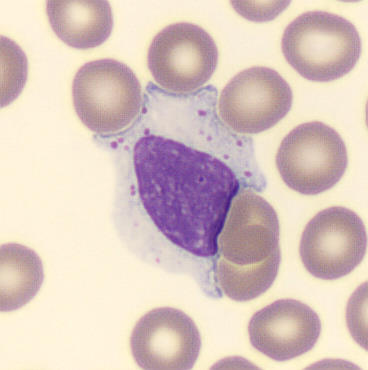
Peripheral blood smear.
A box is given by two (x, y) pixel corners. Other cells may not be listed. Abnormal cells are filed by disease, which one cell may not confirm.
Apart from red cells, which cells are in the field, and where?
Large granular lymphocyte: (111, 78)-(257, 301)